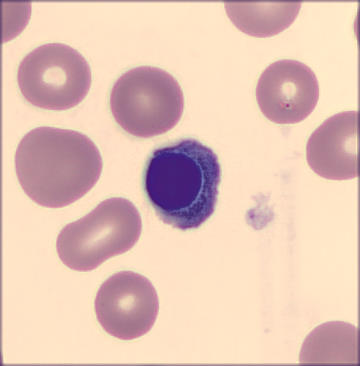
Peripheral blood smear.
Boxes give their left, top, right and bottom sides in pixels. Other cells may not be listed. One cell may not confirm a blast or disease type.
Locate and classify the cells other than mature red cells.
Erythroblast: left=143, top=136, right=221, bottom=230